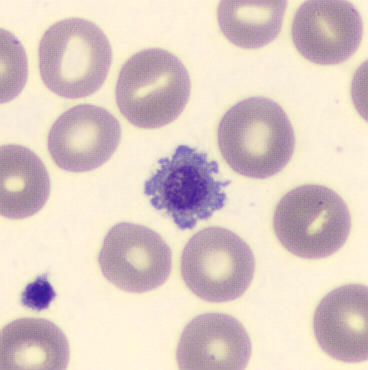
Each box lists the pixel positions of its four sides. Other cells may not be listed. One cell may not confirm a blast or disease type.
Stained blood film.
Giant platelet: left=139, top=144, right=230, bottom=230